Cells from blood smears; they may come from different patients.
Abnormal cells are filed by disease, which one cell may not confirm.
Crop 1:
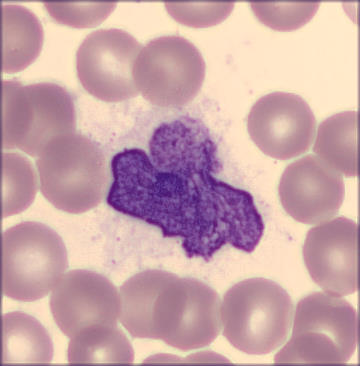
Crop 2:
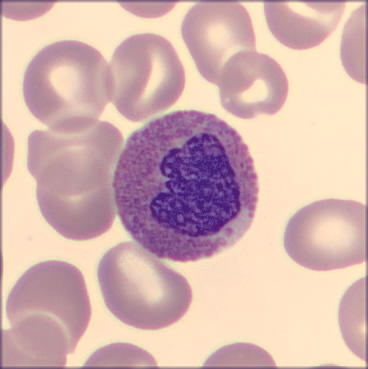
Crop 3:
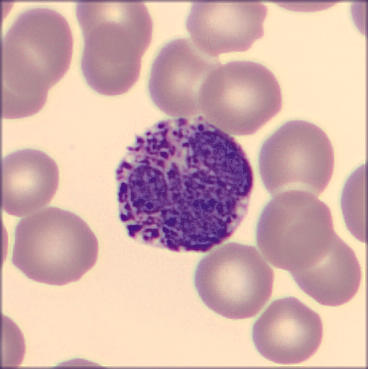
Crop 1: lysed cell
Crop 2: eosinophil
Crop 3: basophil